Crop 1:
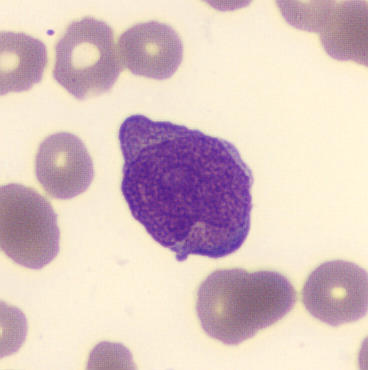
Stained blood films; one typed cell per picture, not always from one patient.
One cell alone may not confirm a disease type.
Acute promyelocytic leukemia (AML-M3) cell.
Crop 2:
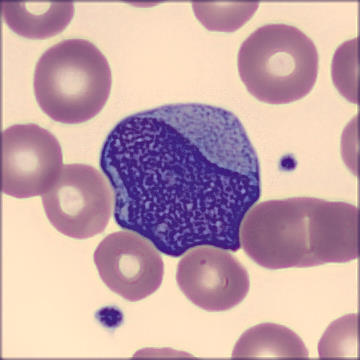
Myeloblast.
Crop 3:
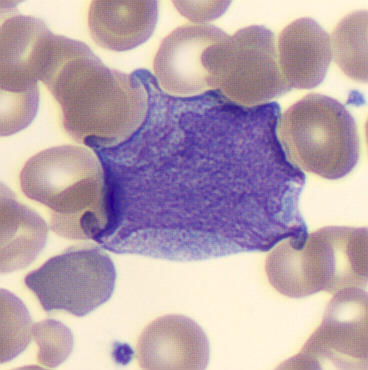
Acute promyelocytic leukemia (AML-M3) cell.
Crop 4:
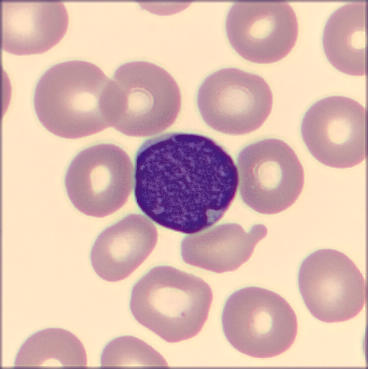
Follicular lymphoma cell.
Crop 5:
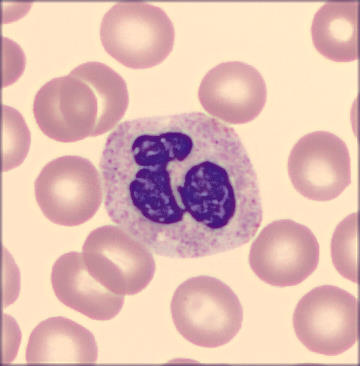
Neutrophil.
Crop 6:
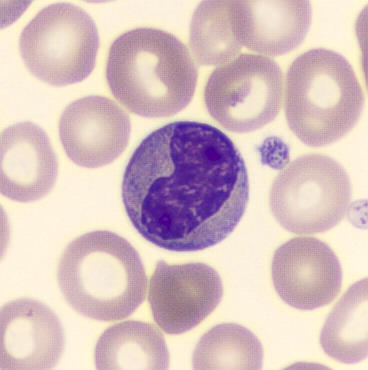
Metamyelocyte.
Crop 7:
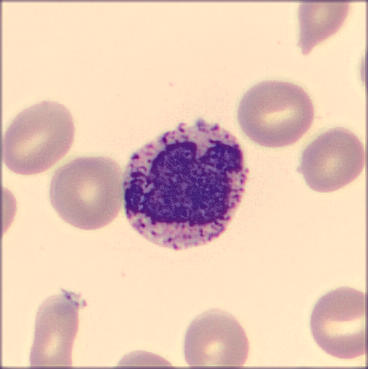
Basophil.
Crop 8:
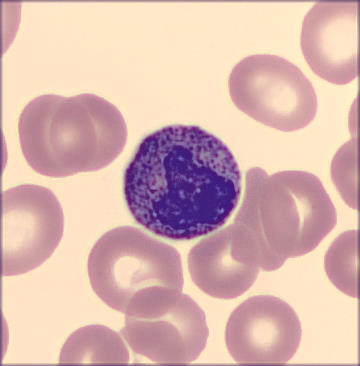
Neutrophil.